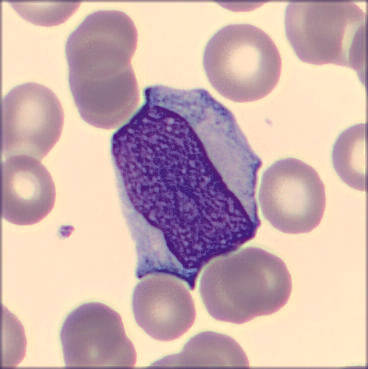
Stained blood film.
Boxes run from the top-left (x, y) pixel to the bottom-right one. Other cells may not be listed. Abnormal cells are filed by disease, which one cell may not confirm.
Myeloblast: (109, 84) to (260, 288)